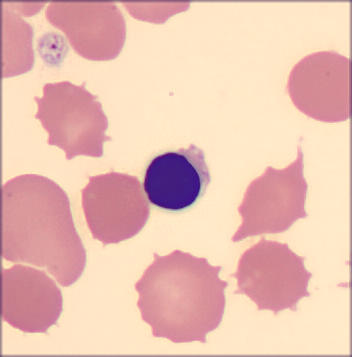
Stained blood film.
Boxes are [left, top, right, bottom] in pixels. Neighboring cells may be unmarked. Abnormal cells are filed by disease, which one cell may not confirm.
[141, 142, 213, 213]: erythroblast